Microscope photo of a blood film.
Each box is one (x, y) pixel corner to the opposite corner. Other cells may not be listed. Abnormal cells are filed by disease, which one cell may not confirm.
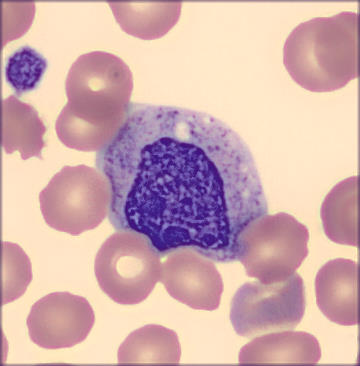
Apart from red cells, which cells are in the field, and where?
Myelocyte: (95, 103) to (268, 265)